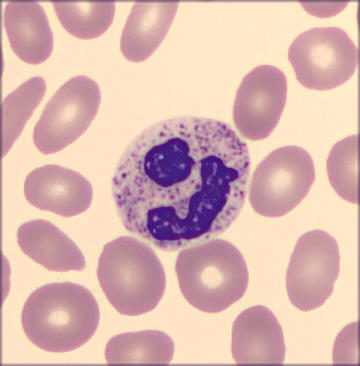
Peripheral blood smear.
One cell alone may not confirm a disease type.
Cell type: neutrophil.